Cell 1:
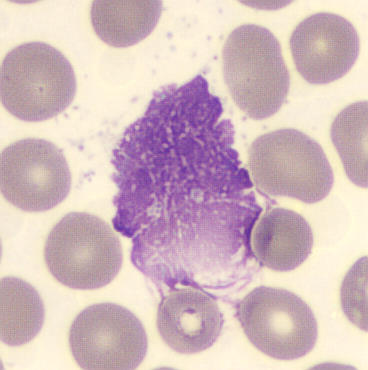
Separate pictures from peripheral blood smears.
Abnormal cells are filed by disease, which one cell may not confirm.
Lysed cell.
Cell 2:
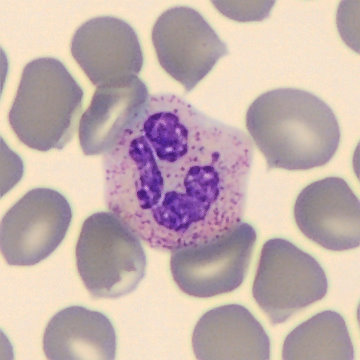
Neutrophil.